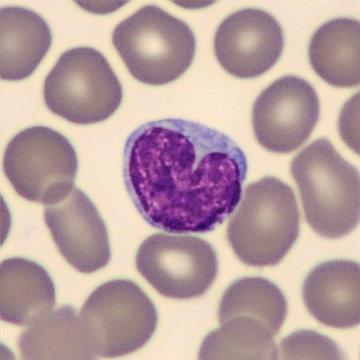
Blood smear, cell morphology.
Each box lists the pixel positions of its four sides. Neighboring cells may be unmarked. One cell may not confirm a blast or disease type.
left=121, top=112, right=250, bottom=236: follicular lymphoma cell